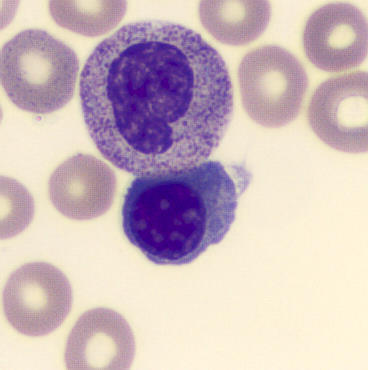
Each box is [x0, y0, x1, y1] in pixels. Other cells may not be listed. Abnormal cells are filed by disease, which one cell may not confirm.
Microscope photo of a blood film.
[119, 158, 241, 268]: erythroblast